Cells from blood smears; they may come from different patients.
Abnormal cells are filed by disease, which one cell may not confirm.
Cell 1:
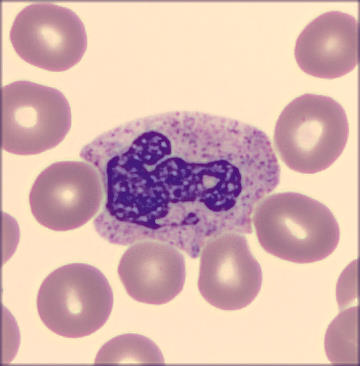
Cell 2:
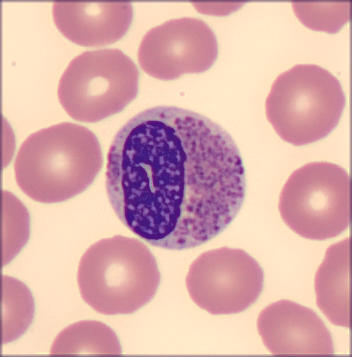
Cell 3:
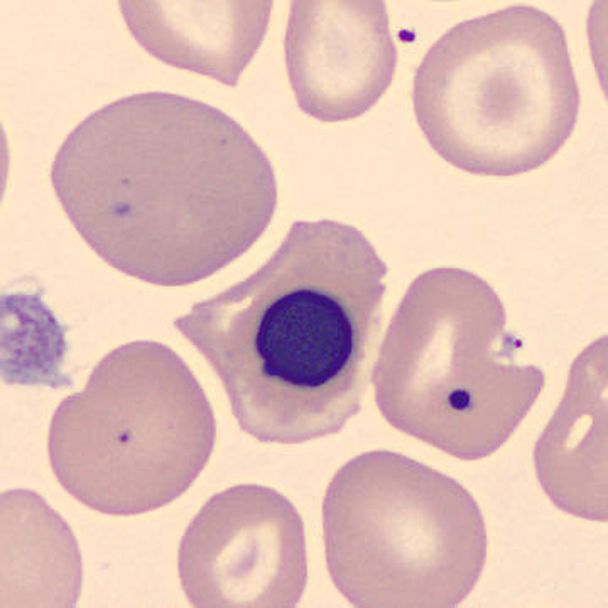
Cell 1: neutrophil
Cell 2: eosinophil
Cell 3: erythroblast